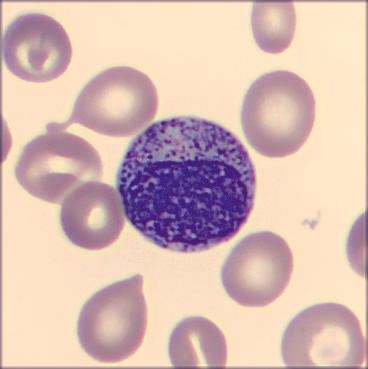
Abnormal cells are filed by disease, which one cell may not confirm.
Stained blood film.
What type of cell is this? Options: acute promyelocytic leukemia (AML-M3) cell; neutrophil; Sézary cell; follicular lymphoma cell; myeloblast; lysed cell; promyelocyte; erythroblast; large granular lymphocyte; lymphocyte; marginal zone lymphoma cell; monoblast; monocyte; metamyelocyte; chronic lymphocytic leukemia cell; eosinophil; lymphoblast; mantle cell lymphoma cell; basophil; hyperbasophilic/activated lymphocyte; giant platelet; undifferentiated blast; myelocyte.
The cell is a myelocyte.